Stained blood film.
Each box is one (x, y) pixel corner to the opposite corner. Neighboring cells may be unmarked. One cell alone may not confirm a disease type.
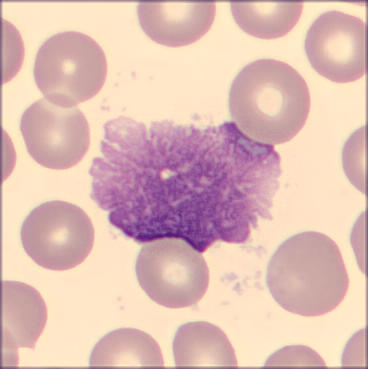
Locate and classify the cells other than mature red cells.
Lysed cell: (86, 116) to (282, 257)